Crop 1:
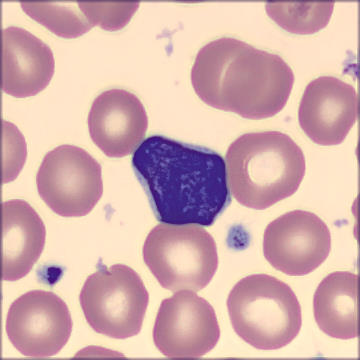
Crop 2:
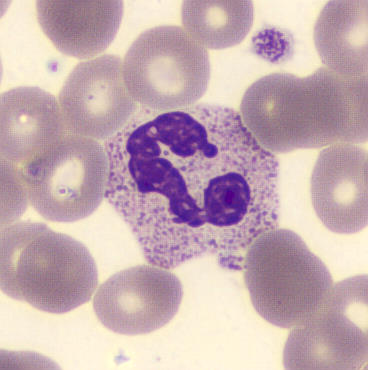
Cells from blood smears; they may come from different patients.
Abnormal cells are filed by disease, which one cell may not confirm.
Crop 1: chronic lymphocytic leukemia cell
Crop 2: neutrophil